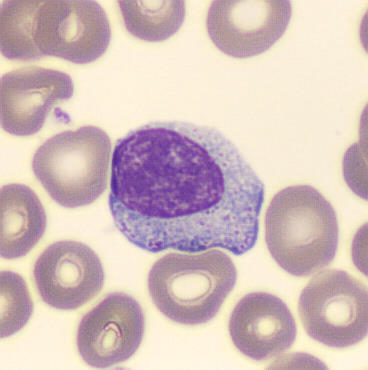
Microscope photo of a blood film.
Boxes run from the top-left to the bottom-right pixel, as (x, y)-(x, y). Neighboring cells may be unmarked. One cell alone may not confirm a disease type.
Large granular lymphocyte: (104, 117)-(266, 263)